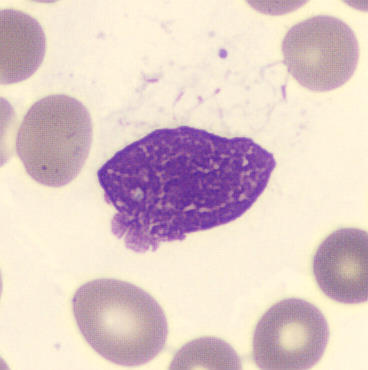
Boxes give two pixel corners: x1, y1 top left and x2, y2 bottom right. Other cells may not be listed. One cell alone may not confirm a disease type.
Stained blood film.
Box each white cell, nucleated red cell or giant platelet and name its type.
Lysed cell: x1=95 y1=121 x2=278 y2=255